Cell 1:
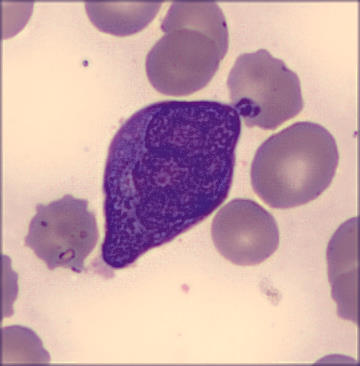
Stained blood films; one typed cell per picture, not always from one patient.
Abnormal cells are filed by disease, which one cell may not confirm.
Acute promyelocytic leukemia (AML-M3) cell.
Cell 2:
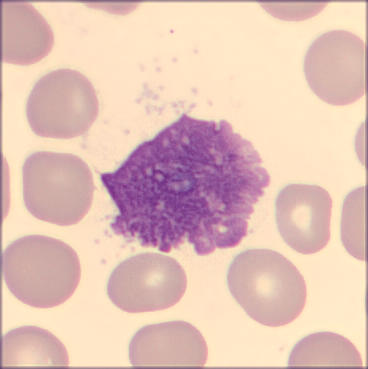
Lysed cell.